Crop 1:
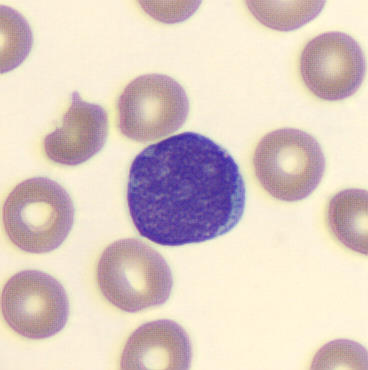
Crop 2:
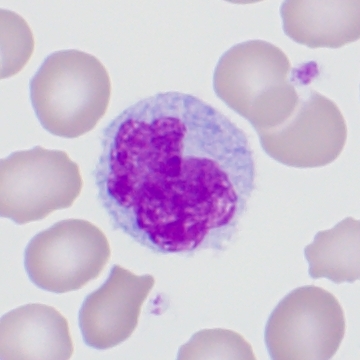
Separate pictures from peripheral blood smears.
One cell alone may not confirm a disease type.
Crop 1: undifferentiated blast
Crop 2: monocyte